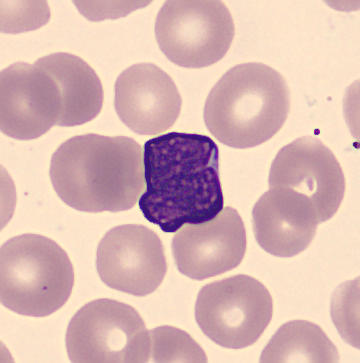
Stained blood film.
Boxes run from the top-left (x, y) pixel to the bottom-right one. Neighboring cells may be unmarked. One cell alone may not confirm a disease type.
Follicular lymphoma cell: (137, 130) to (222, 232)